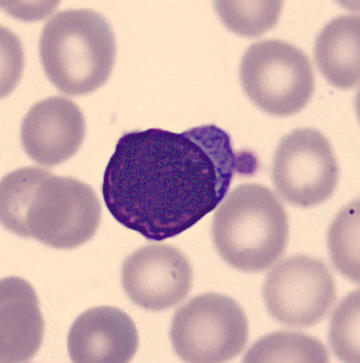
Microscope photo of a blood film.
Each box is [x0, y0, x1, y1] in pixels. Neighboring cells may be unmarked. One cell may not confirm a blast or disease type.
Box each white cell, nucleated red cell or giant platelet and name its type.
Sézary cell: [101, 122, 235, 241]